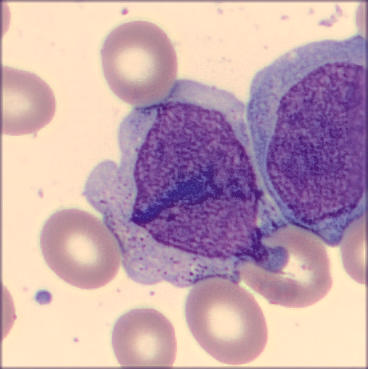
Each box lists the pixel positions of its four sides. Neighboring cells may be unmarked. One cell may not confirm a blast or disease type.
Stained blood film.
Monoblast: left=89, top=79, right=266, bottom=290
Monoblast: left=238, top=29, right=368, bottom=213